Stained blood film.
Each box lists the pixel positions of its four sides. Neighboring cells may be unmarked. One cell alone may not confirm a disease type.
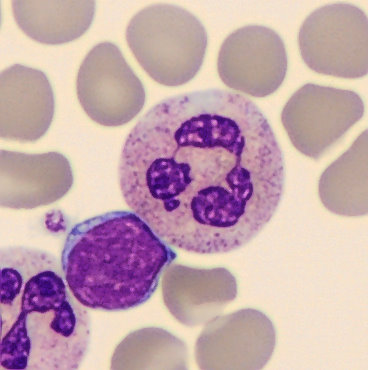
Lymphocyte: left=62, top=209, right=173, bottom=314
Neutrophil: left=116, top=86, right=286, bottom=256